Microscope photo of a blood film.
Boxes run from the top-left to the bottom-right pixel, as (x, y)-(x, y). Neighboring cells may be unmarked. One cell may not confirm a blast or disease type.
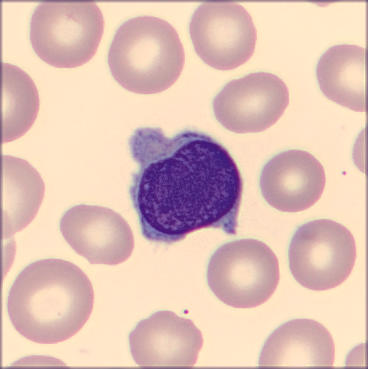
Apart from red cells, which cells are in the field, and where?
Sézary cell: (128, 125)-(242, 245)